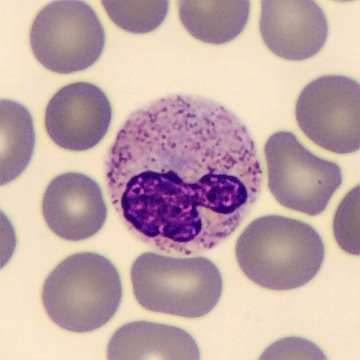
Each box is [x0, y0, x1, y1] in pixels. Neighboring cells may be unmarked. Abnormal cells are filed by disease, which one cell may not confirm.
Peripheral blood smear.
Neutrophil: [103, 91, 264, 258]